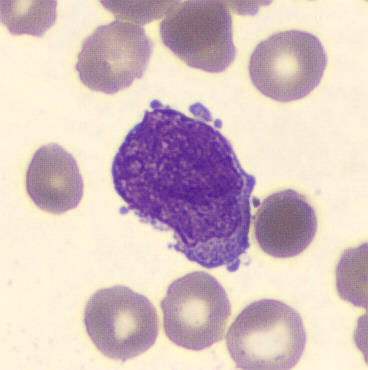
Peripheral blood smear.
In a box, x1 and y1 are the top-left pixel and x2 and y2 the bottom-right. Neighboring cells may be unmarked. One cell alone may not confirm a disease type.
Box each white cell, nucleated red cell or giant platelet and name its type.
Acute promyelocytic leukemia (AML-M3) cell: x1=109 y1=99 x2=255 y2=272